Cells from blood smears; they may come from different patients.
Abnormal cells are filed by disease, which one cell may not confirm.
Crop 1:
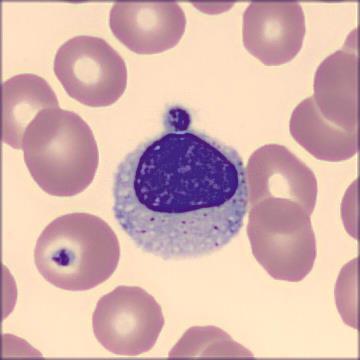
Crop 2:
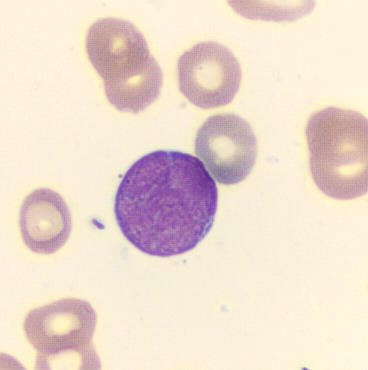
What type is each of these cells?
Crop 1: large granular lymphocyte
Crop 2: lymphoblast